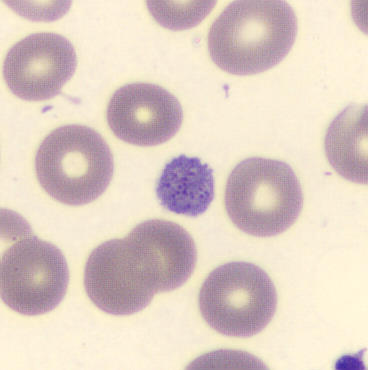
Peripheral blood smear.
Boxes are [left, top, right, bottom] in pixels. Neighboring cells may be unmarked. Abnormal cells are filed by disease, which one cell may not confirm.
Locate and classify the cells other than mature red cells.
Giant platelet: [327, 347, 367, 369]